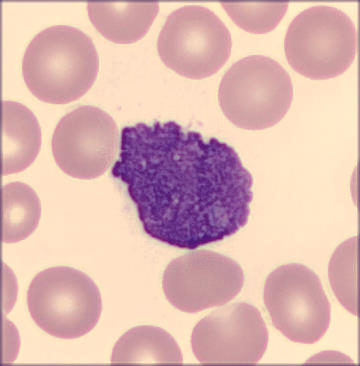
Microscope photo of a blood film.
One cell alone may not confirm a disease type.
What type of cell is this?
Lysed cell.